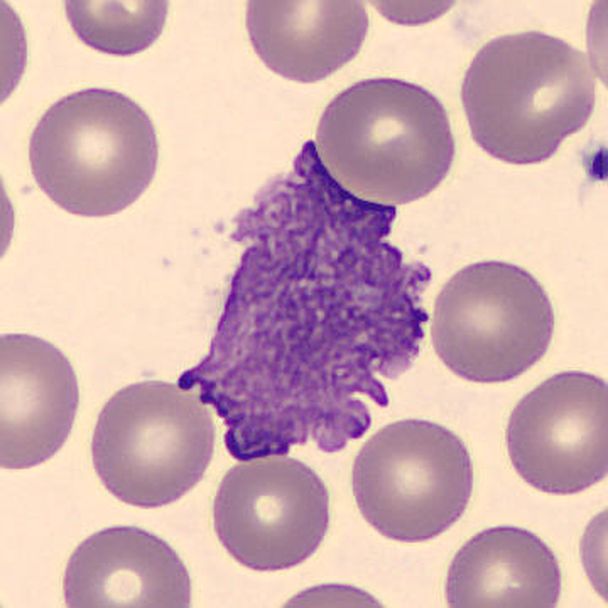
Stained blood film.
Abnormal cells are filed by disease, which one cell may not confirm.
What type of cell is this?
The cell is a lysed cell.